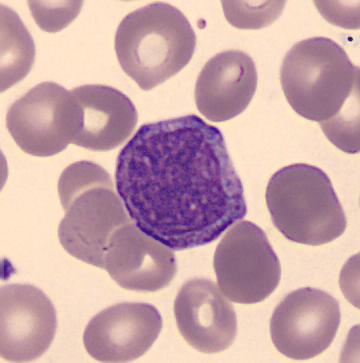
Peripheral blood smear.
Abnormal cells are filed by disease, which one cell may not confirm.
This is a myelocyte.